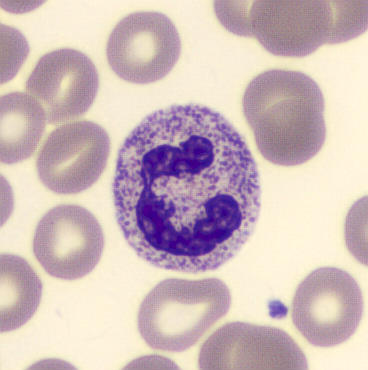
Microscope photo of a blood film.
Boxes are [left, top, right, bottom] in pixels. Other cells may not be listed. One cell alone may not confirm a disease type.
Neutrophil: [109, 101, 263, 275]